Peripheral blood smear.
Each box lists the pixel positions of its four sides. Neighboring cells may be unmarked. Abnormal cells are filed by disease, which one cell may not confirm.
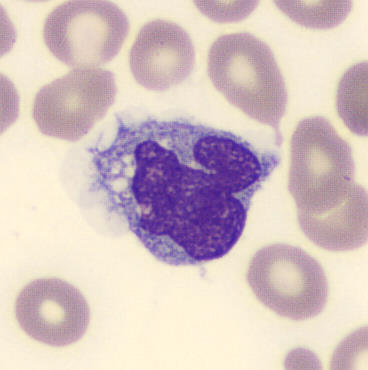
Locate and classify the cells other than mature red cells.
Monocyte: left=72, top=108, right=284, bottom=269